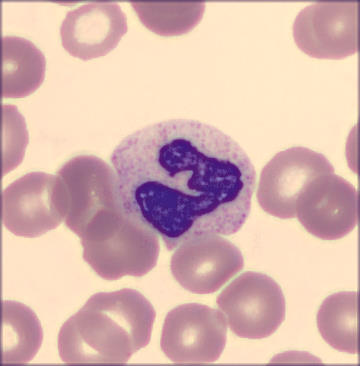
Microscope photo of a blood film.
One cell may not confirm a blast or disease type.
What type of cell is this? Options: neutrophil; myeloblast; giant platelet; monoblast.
The cell is a neutrophil.